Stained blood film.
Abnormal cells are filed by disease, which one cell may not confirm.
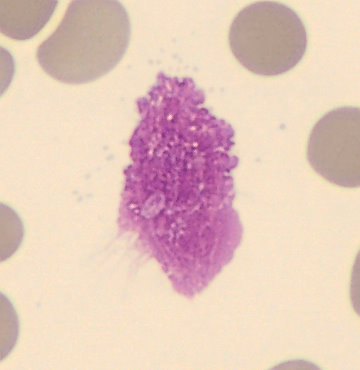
The cell is a lysed cell.